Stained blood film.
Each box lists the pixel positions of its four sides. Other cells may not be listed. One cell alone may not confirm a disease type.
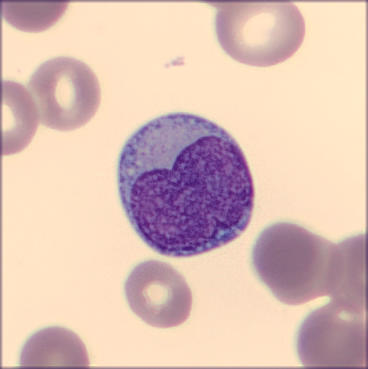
left=114, top=109, right=255, bottom=259: myeloblast